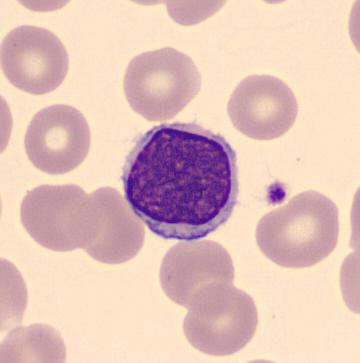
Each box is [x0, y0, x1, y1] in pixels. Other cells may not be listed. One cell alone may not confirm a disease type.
Blood smear, cell morphology.
[121, 120, 240, 240]: marginal zone lymphoma cell